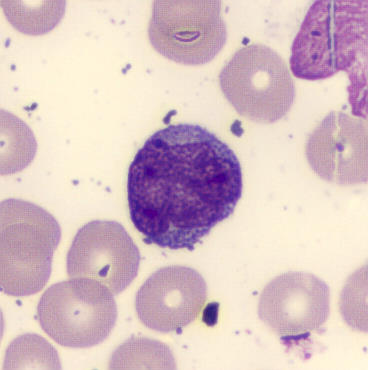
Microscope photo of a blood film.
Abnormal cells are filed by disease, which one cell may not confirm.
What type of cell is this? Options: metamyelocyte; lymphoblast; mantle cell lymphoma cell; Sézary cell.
This is a lymphoblast.